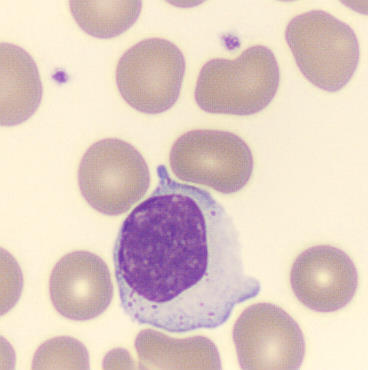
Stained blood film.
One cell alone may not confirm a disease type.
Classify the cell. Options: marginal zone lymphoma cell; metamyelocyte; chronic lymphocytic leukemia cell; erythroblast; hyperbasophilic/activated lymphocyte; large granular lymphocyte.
Large granular lymphocyte.